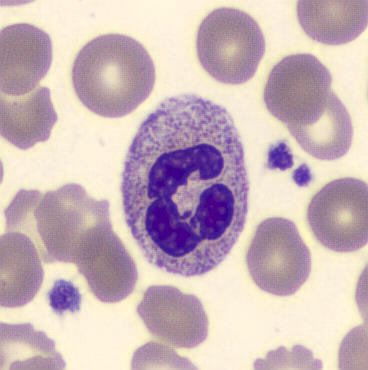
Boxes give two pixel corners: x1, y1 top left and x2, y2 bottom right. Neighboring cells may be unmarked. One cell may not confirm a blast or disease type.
Stained blood film.
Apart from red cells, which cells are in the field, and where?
Neutrophil: x1=118 y1=92 x2=252 y2=281